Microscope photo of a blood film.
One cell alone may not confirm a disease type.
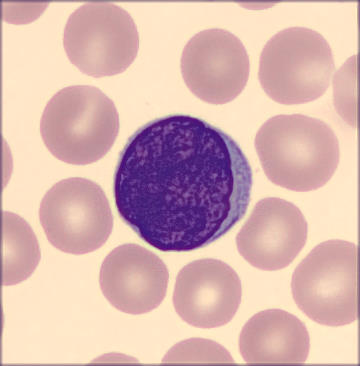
This is a Sézary cell.